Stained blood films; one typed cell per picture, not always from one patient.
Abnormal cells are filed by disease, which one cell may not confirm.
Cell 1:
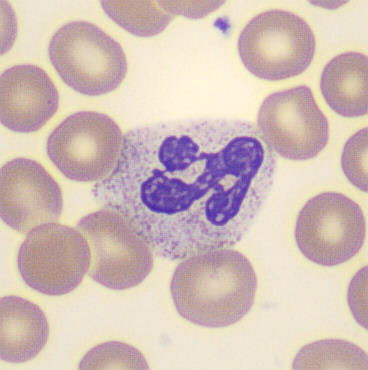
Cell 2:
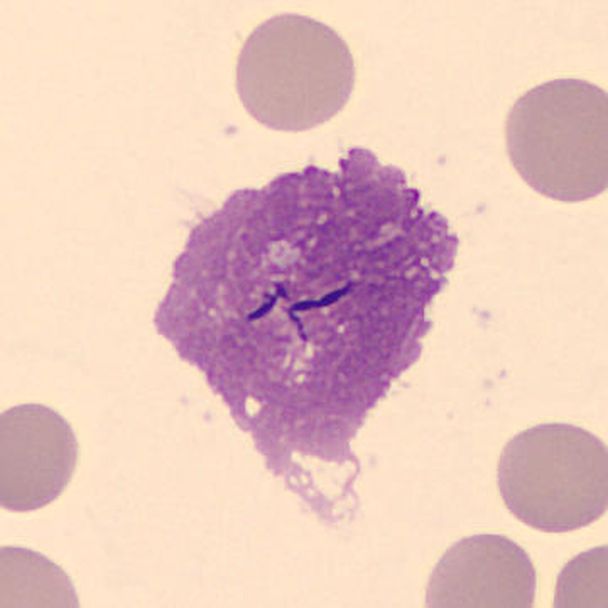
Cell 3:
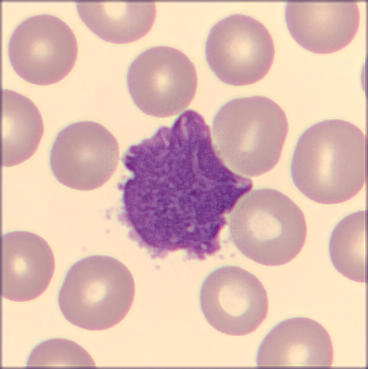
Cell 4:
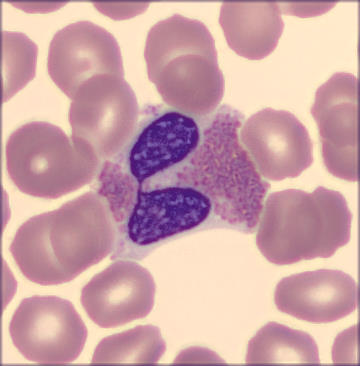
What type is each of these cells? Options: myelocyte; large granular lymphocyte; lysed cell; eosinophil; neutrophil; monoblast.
Cell 1: neutrophil
Cell 2: lysed cell
Cell 3: lysed cell
Cell 4: eosinophil